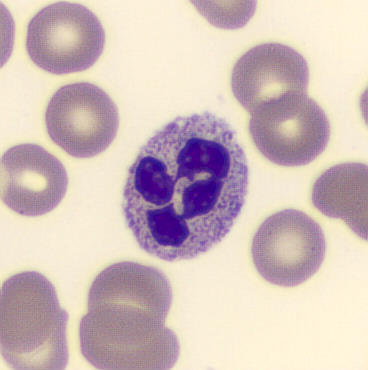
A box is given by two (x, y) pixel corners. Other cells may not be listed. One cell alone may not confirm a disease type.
Peripheral blood smear.
(121, 109)-(253, 264): neutrophil